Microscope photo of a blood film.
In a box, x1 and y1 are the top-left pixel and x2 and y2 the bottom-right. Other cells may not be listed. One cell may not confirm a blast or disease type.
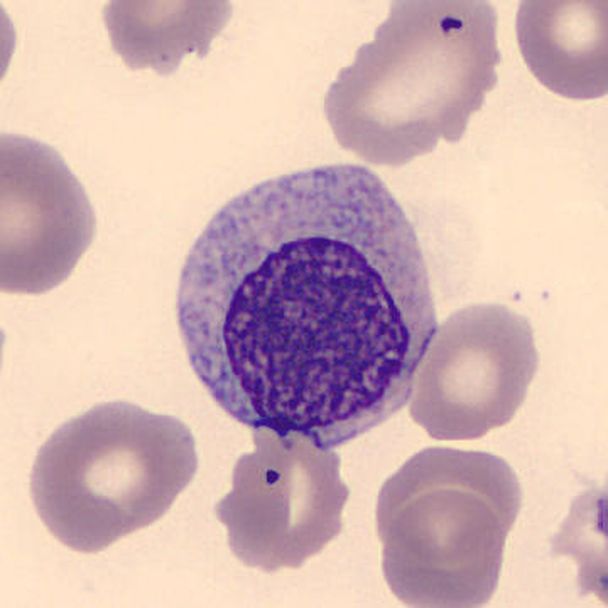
Large granular lymphocyte: x1=174 y1=166 x2=438 y2=450